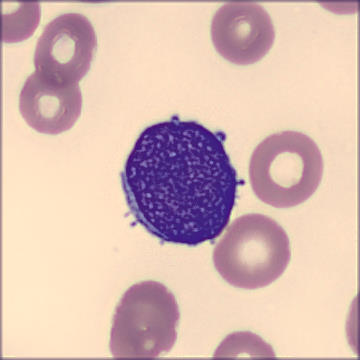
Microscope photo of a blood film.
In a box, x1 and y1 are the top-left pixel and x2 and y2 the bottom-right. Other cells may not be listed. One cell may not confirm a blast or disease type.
x1=120 y1=115 x2=239 y2=248: undifferentiated blast